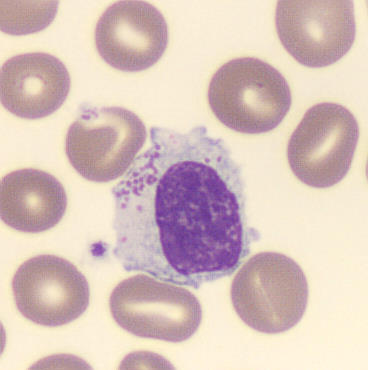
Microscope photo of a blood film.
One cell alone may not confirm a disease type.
Classified as a large granular lymphocyte.